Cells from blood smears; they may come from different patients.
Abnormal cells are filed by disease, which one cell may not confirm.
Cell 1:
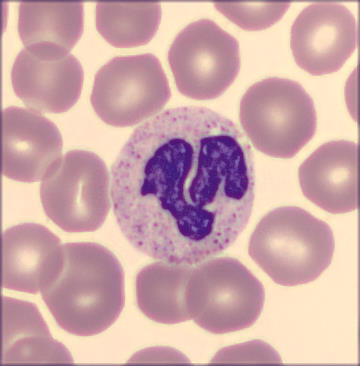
Neutrophil.
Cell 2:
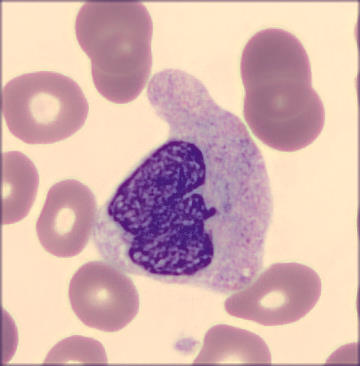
Monocyte.
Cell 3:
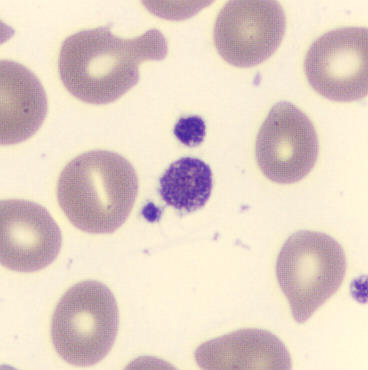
Giant platelet.
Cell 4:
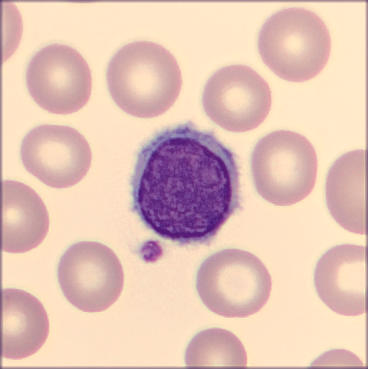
Marginal zone lymphoma cell.